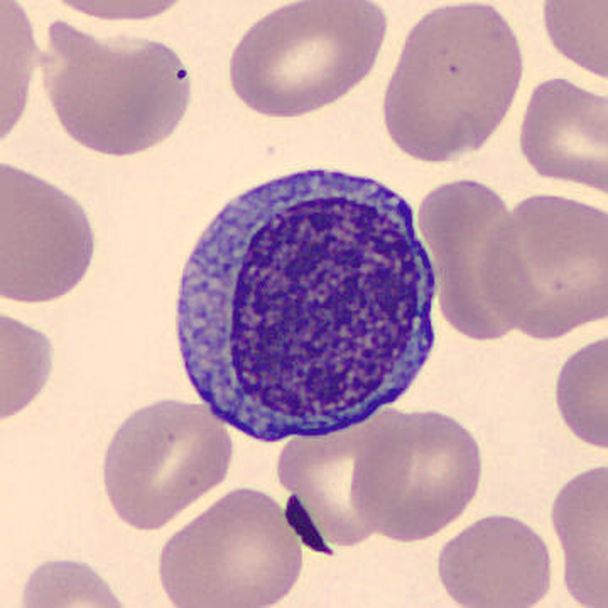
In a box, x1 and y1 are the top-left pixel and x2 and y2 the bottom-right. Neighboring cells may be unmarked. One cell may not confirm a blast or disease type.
Blood smear, cell morphology.
x1=174 y1=166 x2=438 y2=443: monoblast